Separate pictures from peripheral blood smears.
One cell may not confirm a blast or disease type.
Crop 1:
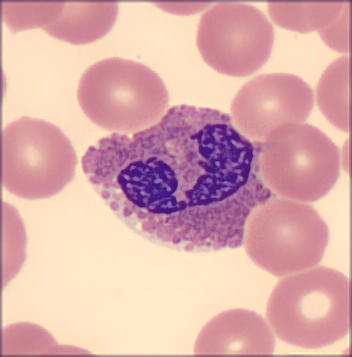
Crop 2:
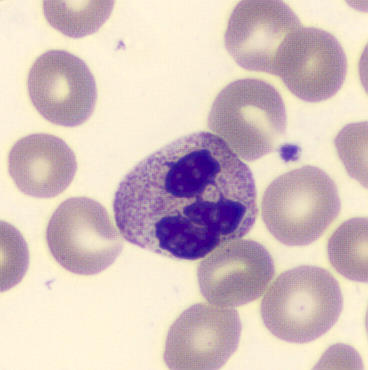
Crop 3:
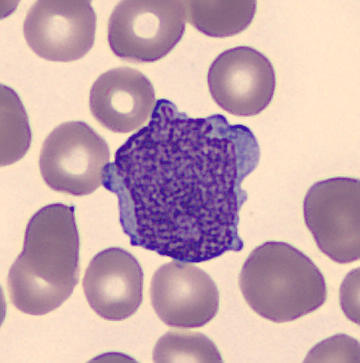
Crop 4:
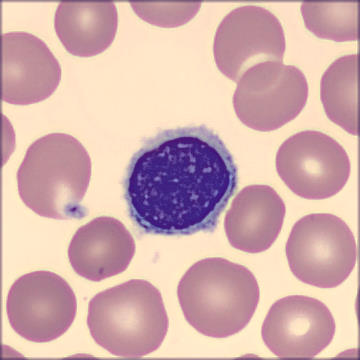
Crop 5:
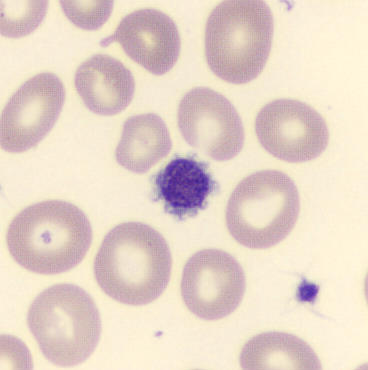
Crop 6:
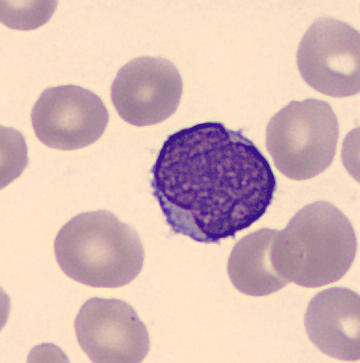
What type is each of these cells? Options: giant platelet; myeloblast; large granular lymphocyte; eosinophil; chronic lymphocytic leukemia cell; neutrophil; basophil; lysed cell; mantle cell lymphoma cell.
Crop 1: eosinophil
Crop 2: neutrophil
Crop 3: myeloblast
Crop 4: chronic lymphocytic leukemia cell
Crop 5: giant platelet
Crop 6: mantle cell lymphoma cell